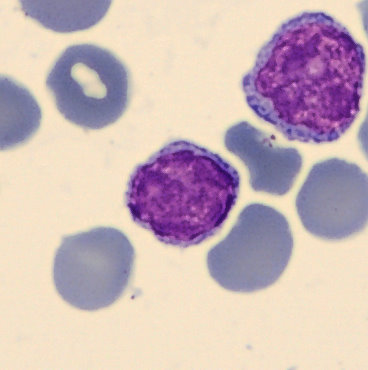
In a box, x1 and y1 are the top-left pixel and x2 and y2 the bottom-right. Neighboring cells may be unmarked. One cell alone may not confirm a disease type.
Blood smear, cell morphology.
Chronic lymphocytic leukemia cell: x1=124 y1=136 x2=241 y2=250
Chronic lymphocytic leukemia cell: x1=240 y1=8 x2=367 y2=146